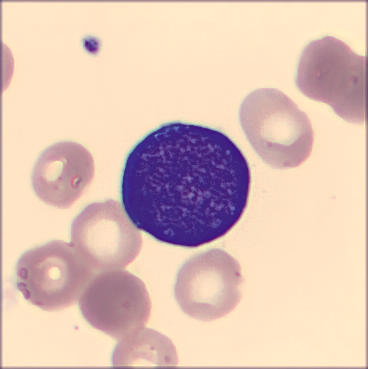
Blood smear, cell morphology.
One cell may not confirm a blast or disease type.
The cell is a lymphoblast.